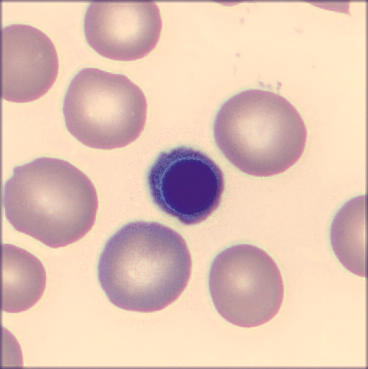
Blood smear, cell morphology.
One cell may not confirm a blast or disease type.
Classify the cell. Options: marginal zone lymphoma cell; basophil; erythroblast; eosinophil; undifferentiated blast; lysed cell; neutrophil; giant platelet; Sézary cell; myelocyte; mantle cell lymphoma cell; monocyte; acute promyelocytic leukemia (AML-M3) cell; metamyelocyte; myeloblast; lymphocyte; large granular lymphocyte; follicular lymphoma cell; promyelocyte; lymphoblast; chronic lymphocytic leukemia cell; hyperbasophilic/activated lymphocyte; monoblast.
Erythroblast.